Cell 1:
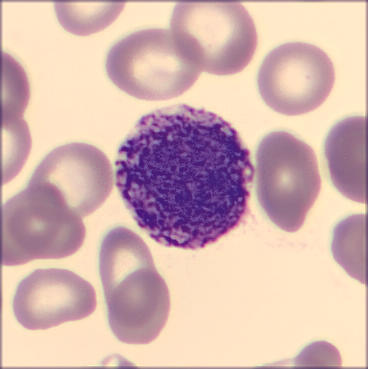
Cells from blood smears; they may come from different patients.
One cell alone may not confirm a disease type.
Basophil.
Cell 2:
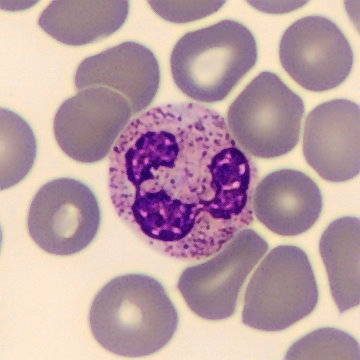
Neutrophil.
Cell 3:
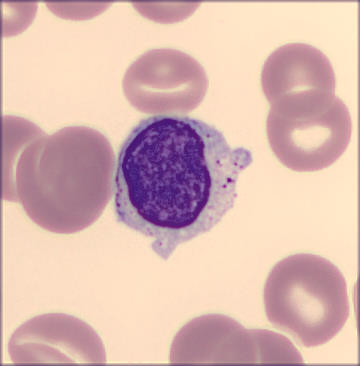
Large granular lymphocyte.